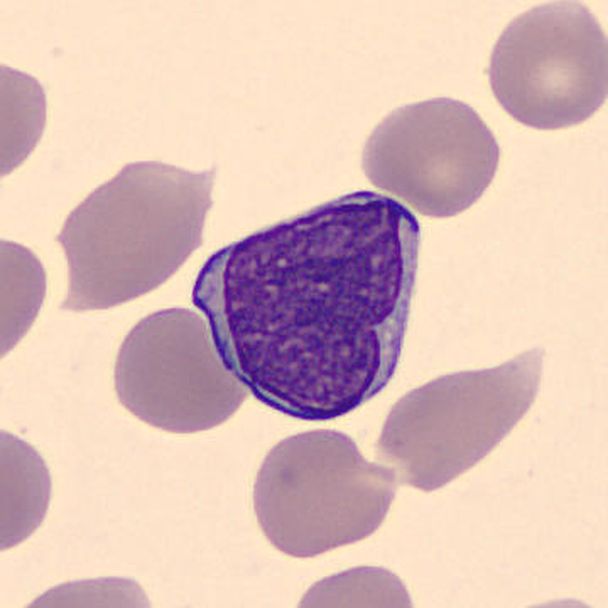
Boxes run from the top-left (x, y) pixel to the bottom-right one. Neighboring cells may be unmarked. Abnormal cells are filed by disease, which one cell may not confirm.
Blood smear, cell morphology.
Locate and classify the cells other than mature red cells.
Marginal zone lymphoma cell: (196, 189) to (427, 427)